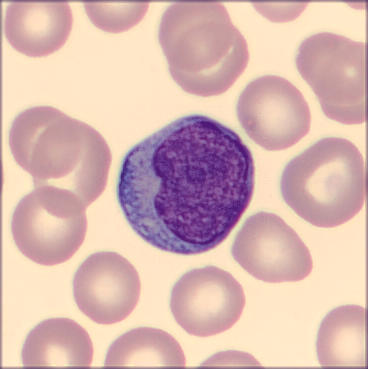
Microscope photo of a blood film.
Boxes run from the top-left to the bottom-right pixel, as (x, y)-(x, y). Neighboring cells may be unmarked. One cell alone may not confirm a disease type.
Hyperbasophilic/activated lymphocyte: (114, 111)-(257, 258)